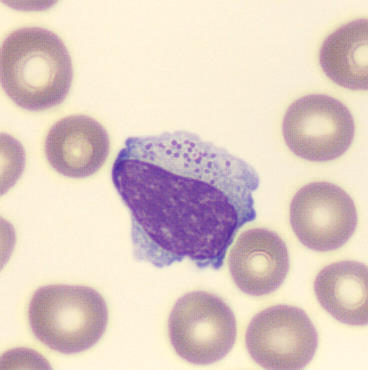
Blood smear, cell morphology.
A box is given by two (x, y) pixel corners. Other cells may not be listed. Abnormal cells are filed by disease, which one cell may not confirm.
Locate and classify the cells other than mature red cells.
Large granular lymphocyte: (109, 126)-(260, 272)